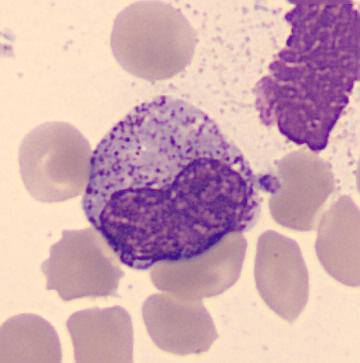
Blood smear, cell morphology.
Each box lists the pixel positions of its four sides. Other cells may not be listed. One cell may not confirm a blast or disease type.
left=81, top=93, right=257, bottom=290: metamyelocyte